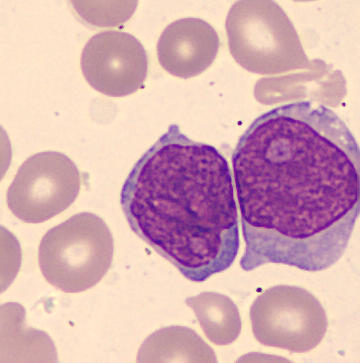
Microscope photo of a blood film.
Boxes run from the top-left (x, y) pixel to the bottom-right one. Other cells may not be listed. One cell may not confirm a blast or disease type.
Undifferentiated blast: (118, 127) to (241, 281)
Myeloblast: (230, 102) to (360, 271)